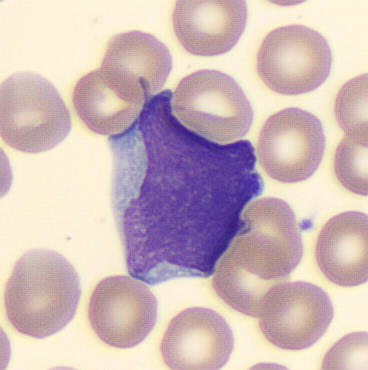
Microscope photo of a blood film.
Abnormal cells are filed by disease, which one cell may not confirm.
Classified as a mantle cell lymphoma cell.